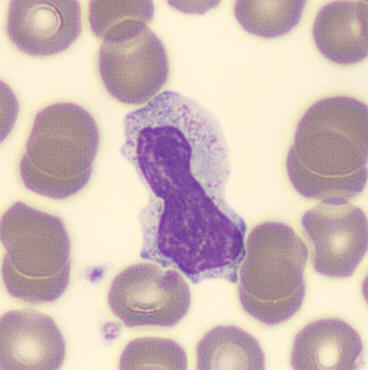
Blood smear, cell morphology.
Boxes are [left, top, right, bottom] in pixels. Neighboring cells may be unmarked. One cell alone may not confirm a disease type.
[122, 89, 246, 287]: large granular lymphocyte